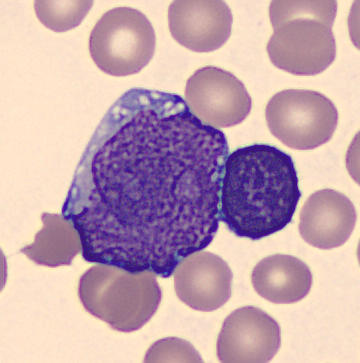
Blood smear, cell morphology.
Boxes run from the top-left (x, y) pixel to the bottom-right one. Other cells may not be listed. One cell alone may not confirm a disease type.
Lymphoblast: (62, 86) to (228, 280)
Lymphocyte: (216, 145) to (304, 240)